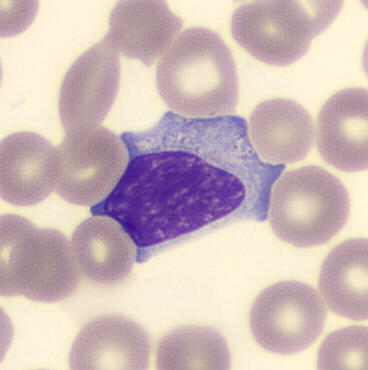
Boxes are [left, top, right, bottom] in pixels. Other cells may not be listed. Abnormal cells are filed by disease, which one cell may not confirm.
Peripheral blood smear.
Hyperbasophilic/activated lymphocyte: [95, 105, 283, 260]